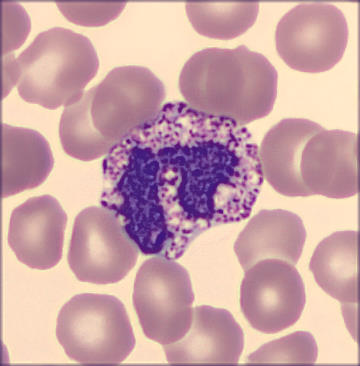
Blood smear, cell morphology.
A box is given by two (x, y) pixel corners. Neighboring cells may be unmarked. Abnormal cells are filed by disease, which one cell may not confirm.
(100, 99)-(260, 260): basophil